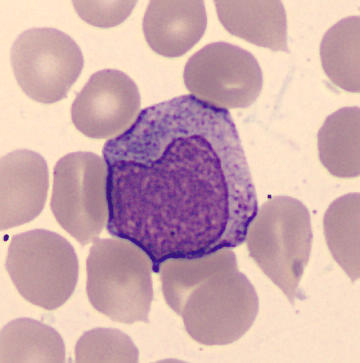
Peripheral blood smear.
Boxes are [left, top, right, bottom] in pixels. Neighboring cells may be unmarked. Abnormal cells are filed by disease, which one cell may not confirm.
[99, 94, 258, 276]: large granular lymphocyte